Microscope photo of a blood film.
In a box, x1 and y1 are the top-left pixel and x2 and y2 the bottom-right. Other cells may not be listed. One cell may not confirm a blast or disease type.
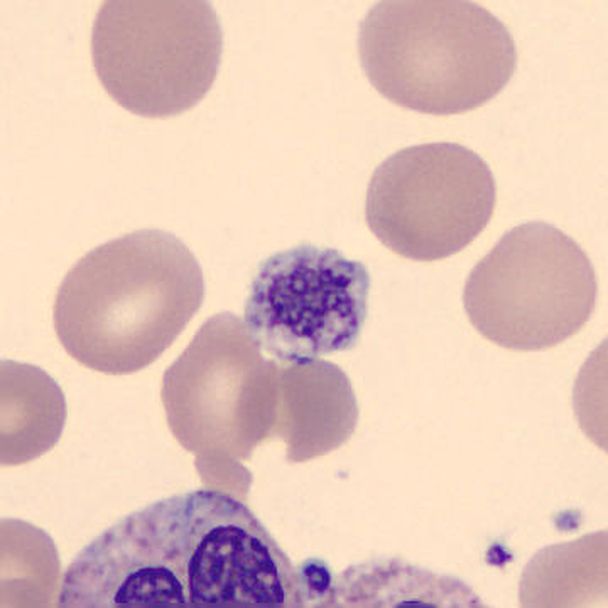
x1=247 y1=241 x2=374 y2=359: giant platelet